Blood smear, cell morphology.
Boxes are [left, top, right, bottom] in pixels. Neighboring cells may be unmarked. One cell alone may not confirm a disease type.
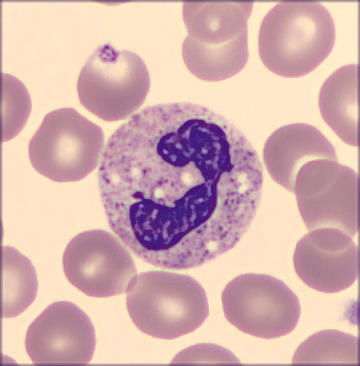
[95, 98, 262, 271]: neutrophil